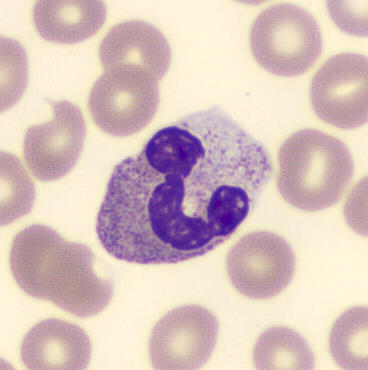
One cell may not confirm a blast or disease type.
Peripheral blood smear.
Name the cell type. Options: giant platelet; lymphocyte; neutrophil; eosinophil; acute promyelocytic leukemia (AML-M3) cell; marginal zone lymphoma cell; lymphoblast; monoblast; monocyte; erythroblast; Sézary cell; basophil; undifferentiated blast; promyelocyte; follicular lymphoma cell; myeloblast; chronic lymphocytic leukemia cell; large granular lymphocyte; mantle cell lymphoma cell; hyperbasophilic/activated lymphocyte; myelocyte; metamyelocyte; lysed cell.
The cell is a neutrophil.